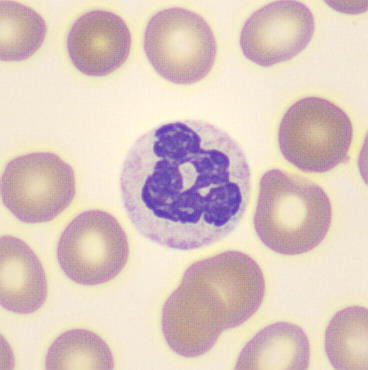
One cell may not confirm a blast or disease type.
Peripheral blood smear.
Neutrophil.